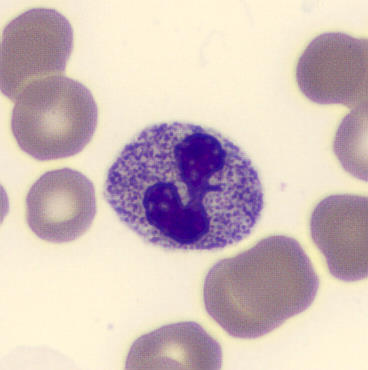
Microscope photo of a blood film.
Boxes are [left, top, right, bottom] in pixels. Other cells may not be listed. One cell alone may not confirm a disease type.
[101, 117, 266, 257]: neutrophil